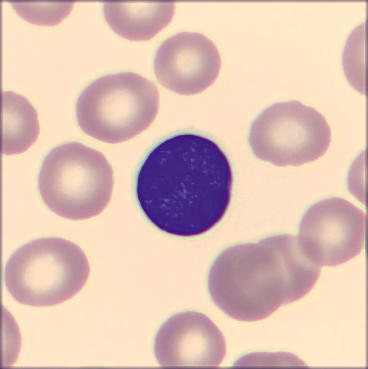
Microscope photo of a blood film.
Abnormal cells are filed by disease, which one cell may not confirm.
The cell is a lymphoblast.